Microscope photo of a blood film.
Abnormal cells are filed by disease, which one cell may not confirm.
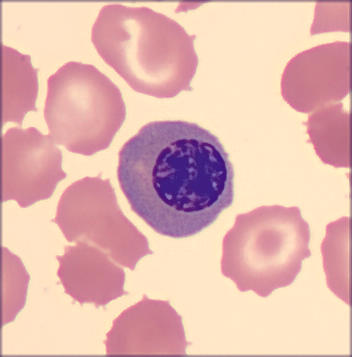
Cell type: erythroblast.